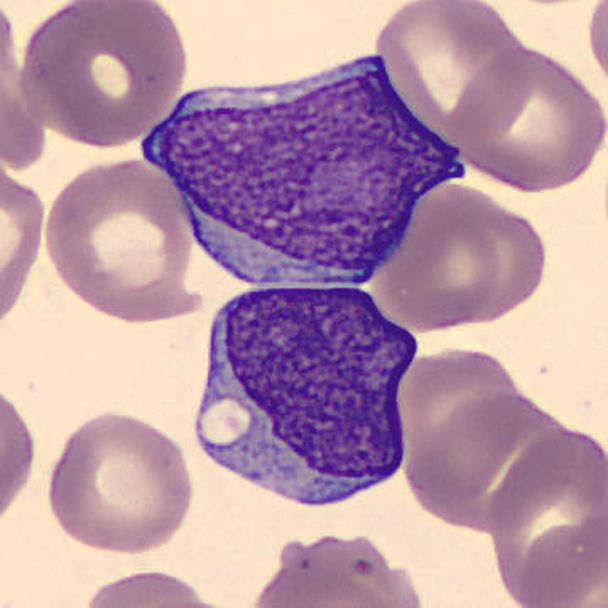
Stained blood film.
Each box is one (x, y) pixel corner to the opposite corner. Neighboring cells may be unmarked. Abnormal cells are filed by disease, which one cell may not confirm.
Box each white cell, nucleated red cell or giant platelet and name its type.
Myeloblast: (142, 53) to (459, 290)
Myeloblast: (194, 280) to (418, 508)